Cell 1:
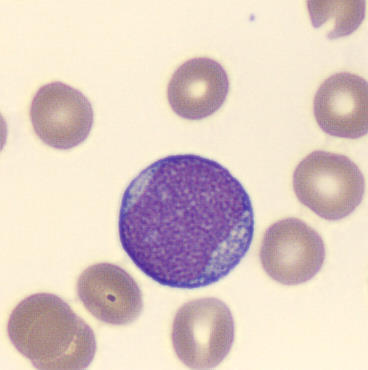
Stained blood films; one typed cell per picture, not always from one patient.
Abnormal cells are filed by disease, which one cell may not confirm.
Undifferentiated blast.
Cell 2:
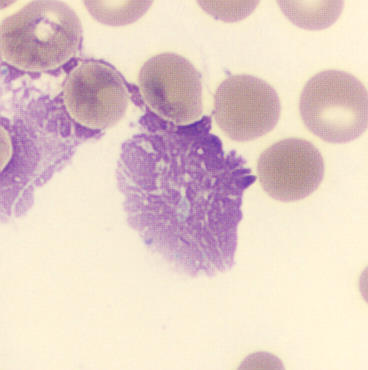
Lysed cell.
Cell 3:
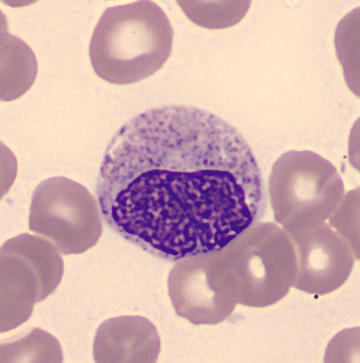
Myelocyte.
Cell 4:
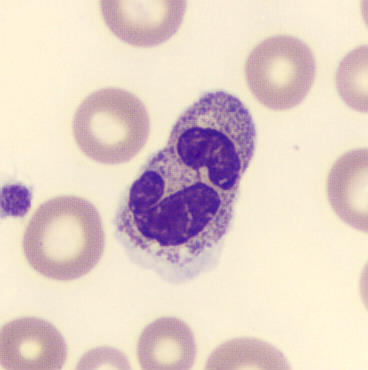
Neutrophil.